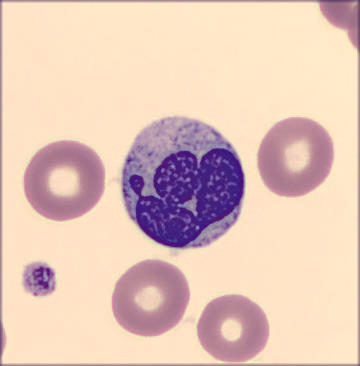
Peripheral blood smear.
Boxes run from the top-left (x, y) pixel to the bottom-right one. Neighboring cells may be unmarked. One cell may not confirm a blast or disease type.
Monocyte: (119, 114) to (247, 252)